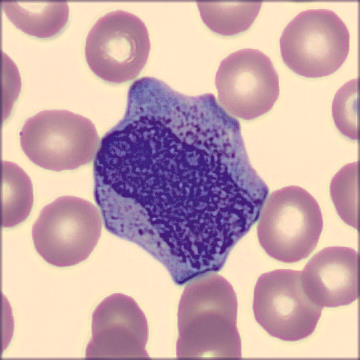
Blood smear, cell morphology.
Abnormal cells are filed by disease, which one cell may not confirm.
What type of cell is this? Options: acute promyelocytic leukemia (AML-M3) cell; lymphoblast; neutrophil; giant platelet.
Acute promyelocytic leukemia (AML-M3) cell.